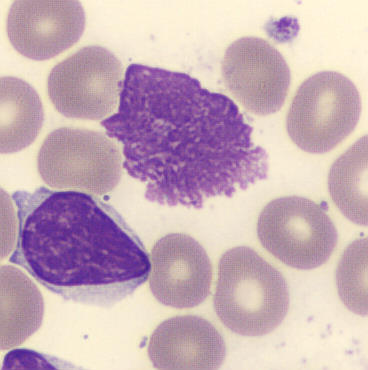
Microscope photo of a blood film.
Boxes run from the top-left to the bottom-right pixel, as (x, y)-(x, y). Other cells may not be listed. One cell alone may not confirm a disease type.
Chronic lymphocytic leukemia cell: (14, 190)-(140, 304)
Lysed cell: (100, 63)-(265, 210)